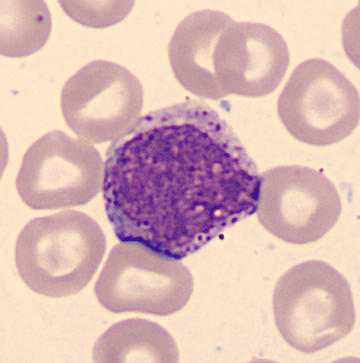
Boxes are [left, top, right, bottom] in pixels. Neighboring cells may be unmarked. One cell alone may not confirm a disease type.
Stained blood film.
Myelocyte: [101, 98, 260, 260]